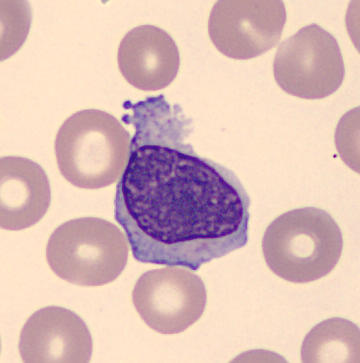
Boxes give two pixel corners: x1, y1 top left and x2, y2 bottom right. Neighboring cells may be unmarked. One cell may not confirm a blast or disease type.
Stained blood film.
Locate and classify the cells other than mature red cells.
Hyperbasophilic/activated lymphocyte: x1=112 y1=99 x2=251 y2=272